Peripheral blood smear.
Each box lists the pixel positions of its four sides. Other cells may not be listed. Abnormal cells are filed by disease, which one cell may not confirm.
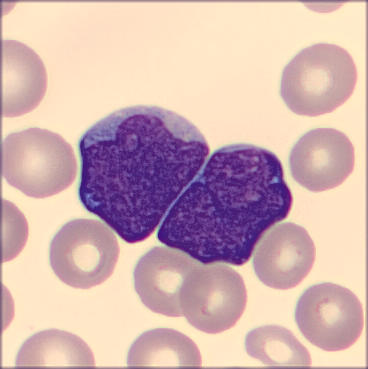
Lymphoblast: left=75, top=101, right=207, bottom=248
Lymphoblast: left=155, top=142, right=292, bottom=267